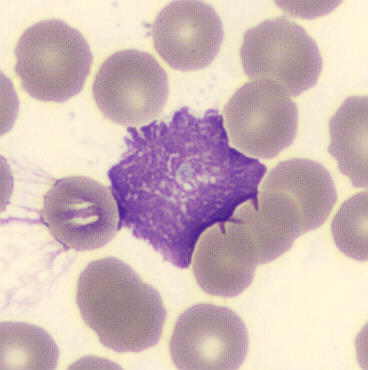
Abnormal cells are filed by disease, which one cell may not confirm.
Peripheral blood smear.
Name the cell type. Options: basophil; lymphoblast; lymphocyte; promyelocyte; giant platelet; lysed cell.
This is a lysed cell.